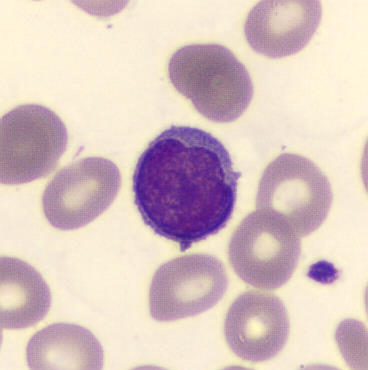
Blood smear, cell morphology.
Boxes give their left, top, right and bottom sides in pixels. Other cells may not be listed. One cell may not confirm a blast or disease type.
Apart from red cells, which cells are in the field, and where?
Lymphocyte: left=130, top=122, right=241, bottom=248